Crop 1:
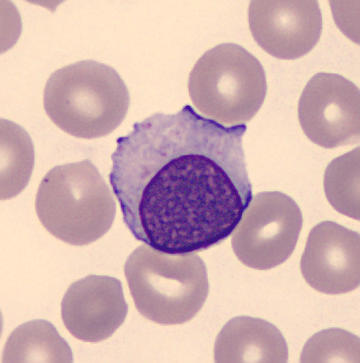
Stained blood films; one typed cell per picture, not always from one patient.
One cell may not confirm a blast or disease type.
Hyperbasophilic/activated lymphocyte.
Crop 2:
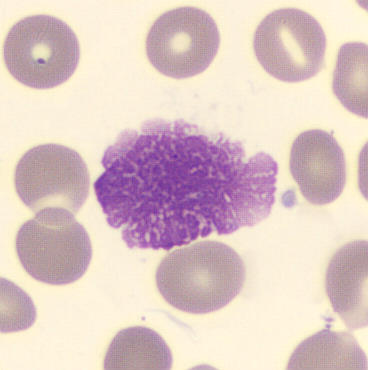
Lysed cell.